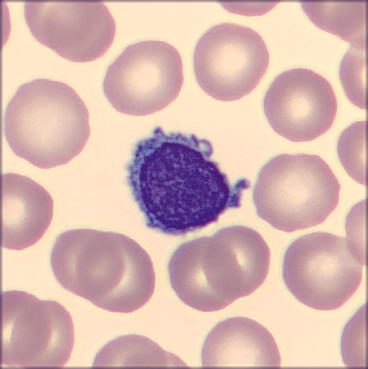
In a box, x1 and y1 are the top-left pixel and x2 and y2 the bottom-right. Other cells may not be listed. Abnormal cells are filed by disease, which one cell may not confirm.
Microscope photo of a blood film.
Lymphocyte: x1=125 y1=126 x2=229 y2=237